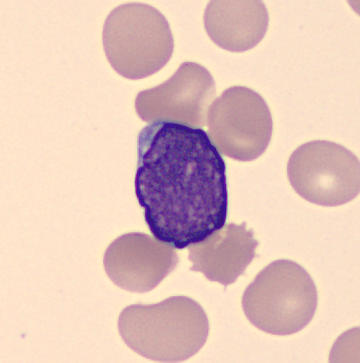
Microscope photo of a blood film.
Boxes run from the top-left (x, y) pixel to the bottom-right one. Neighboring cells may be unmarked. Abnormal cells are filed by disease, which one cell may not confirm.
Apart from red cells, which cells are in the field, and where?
Lymphoblast: (130, 116) to (230, 251)